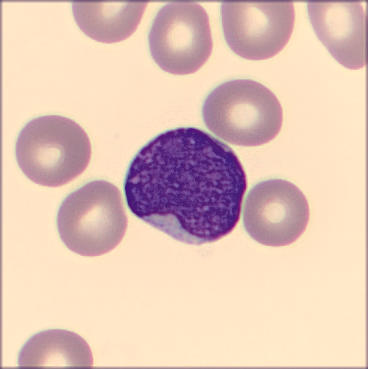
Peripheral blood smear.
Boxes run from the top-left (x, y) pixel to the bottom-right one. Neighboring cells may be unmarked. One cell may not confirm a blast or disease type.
(121, 125) to (247, 247): lymphoblast